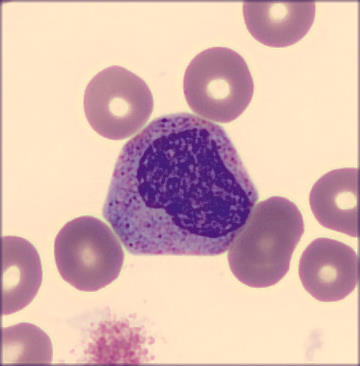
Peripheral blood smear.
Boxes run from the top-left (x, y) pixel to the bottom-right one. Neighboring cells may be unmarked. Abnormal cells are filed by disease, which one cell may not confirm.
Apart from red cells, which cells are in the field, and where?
Myelocyte: (101, 113) to (258, 258)